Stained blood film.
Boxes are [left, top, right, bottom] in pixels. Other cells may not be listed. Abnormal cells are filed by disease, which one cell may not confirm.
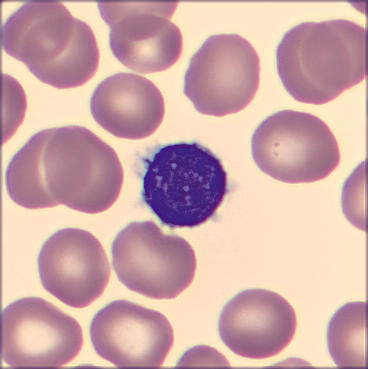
[137, 138, 229, 229]: lymphocyte